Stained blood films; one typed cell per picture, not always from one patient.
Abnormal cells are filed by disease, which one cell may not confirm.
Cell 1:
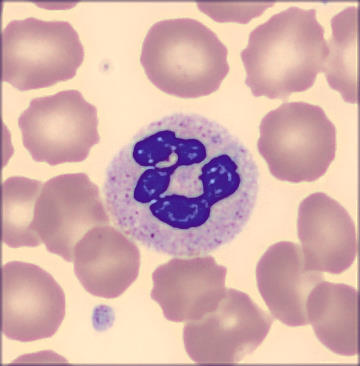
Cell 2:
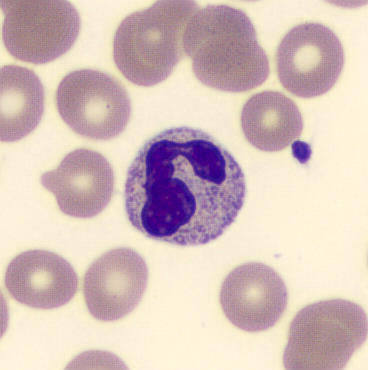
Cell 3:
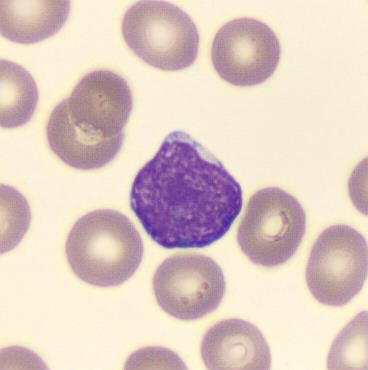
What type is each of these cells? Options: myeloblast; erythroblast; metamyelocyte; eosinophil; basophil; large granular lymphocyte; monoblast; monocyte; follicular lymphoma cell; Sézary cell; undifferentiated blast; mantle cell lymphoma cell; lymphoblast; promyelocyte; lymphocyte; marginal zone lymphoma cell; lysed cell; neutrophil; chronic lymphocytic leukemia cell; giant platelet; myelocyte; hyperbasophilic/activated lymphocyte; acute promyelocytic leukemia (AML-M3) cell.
Cell 1: neutrophil
Cell 2: neutrophil
Cell 3: lymphoblast